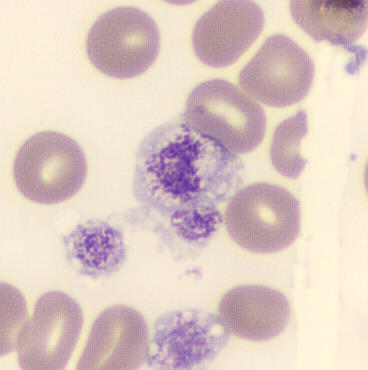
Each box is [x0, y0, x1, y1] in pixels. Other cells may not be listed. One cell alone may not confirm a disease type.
Stained blood film.
Giant platelet: [46, 209, 132, 272]
Giant platelet: [125, 118, 237, 262]
Giant platelet: [140, 290, 225, 370]
3 cells are marked: giant platelet (3).